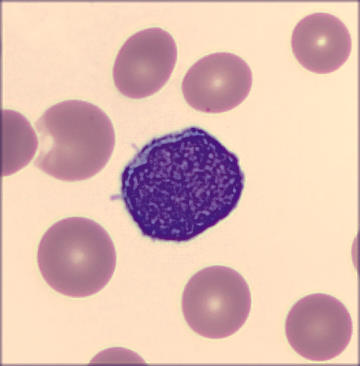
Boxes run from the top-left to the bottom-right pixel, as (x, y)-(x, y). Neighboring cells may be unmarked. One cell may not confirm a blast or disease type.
Stained blood film.
Lymphoblast: (118, 123)-(245, 244)